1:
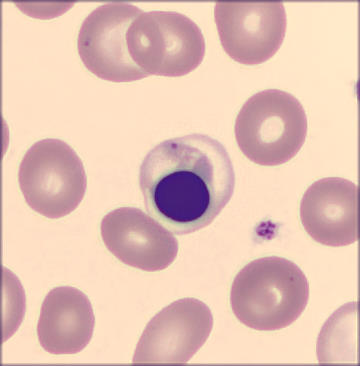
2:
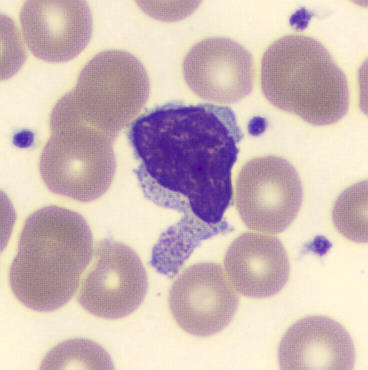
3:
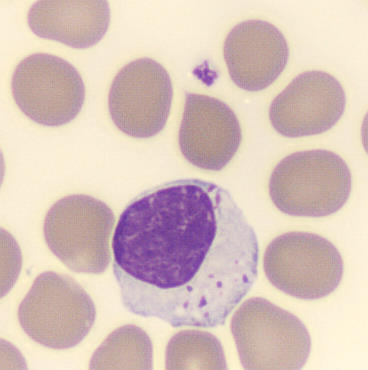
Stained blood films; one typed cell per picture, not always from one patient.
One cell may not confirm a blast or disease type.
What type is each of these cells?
1: erythroblast
2: large granular lymphocyte
3: large granular lymphocyte